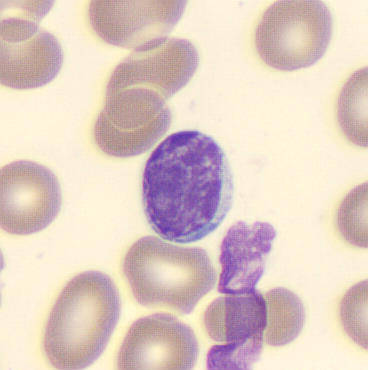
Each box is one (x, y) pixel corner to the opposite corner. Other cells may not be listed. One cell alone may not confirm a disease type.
Peripheral blood smear.
Chronic lymphocytic leukemia cell: (138, 125) to (237, 247)
Lysed cell: (200, 287) to (266, 370)
Lysed cell: (216, 216) to (277, 293)
3 cells are marked: lysed cell (2) and chronic lymphocytic leukemia cell (1).